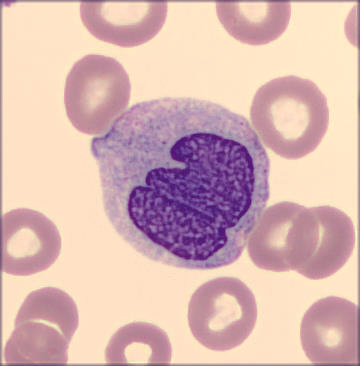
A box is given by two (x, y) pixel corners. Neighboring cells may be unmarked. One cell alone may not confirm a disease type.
Microscope photo of a blood film.
Monocyte: (91, 96)-(271, 272)